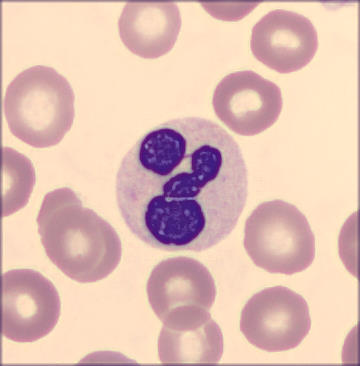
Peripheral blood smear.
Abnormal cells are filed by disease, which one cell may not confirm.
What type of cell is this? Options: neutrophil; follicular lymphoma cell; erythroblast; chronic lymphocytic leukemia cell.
Neutrophil.